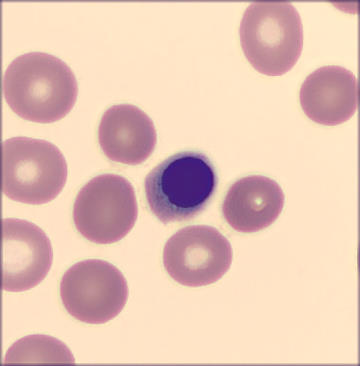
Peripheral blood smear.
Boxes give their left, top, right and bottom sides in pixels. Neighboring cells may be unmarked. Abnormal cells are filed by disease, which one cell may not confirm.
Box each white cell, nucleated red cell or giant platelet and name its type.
Erythroblast: left=143, top=150, right=219, bottom=222